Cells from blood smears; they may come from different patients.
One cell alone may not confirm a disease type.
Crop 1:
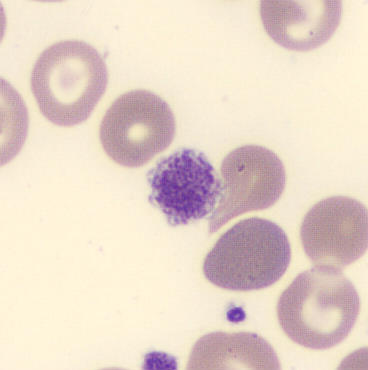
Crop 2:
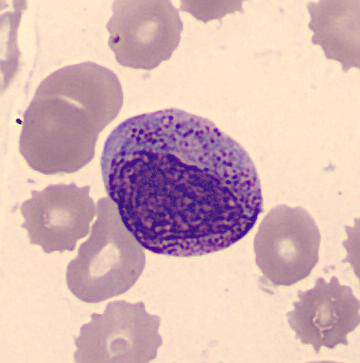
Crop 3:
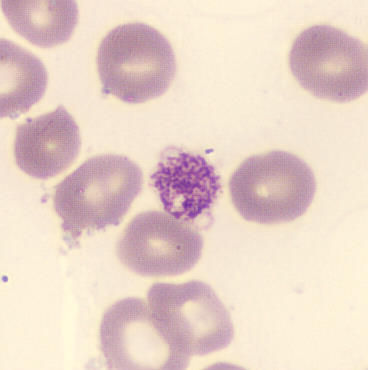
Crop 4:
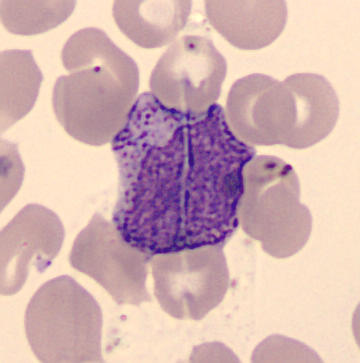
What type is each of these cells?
Crop 1: giant platelet
Crop 2: promyelocyte
Crop 3: giant platelet
Crop 4: myelocyte